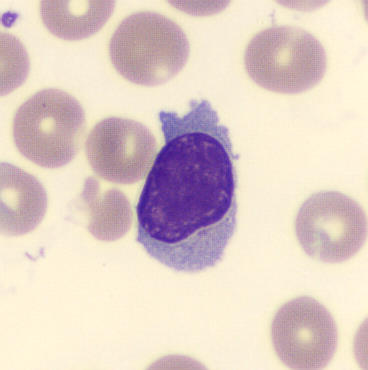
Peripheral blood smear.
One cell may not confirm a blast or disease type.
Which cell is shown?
This is a lymphocyte.